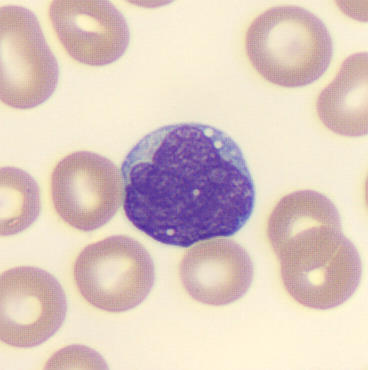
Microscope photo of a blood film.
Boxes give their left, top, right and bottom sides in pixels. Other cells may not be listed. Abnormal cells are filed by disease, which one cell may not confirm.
Lymphoblast: left=117, top=117, right=259, bottom=250